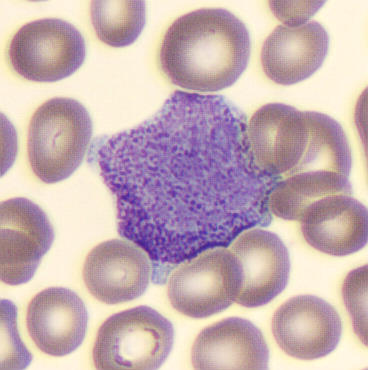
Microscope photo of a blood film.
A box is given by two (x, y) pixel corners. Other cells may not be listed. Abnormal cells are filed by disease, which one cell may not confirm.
Promyelocyte: (94, 84)-(277, 270)